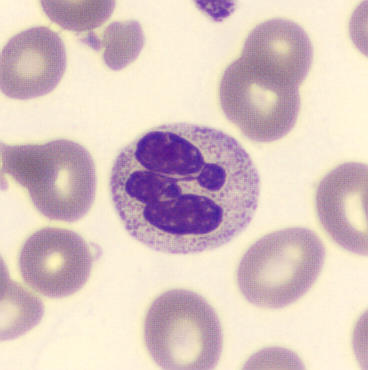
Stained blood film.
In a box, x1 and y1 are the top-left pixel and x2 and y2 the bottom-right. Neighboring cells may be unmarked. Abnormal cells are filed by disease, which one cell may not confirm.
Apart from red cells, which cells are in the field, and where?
Neutrophil: x1=107 y1=119 x2=262 y2=258